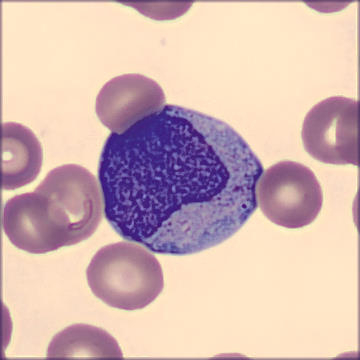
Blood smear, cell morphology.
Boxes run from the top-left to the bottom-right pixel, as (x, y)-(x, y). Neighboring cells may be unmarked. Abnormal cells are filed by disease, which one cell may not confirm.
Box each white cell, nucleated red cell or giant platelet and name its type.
Acute promyelocytic leukemia (AML-M3) cell: (95, 100)-(261, 257)